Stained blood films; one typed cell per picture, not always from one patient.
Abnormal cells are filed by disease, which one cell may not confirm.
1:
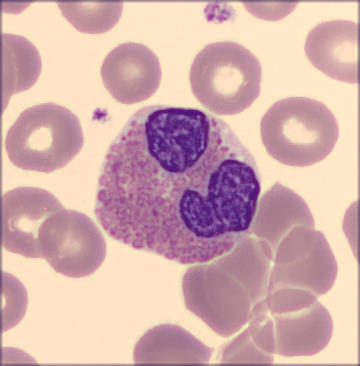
Eosinophil.
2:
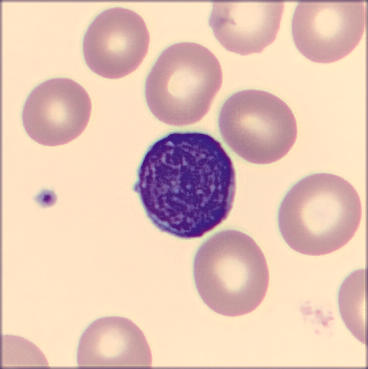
Lymphoblast.
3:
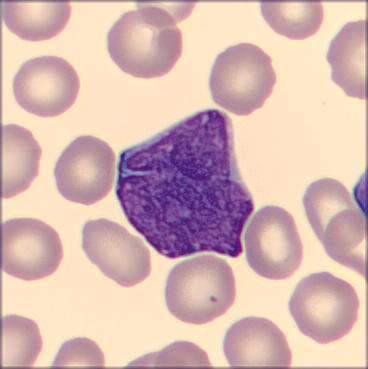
Follicular lymphoma cell.
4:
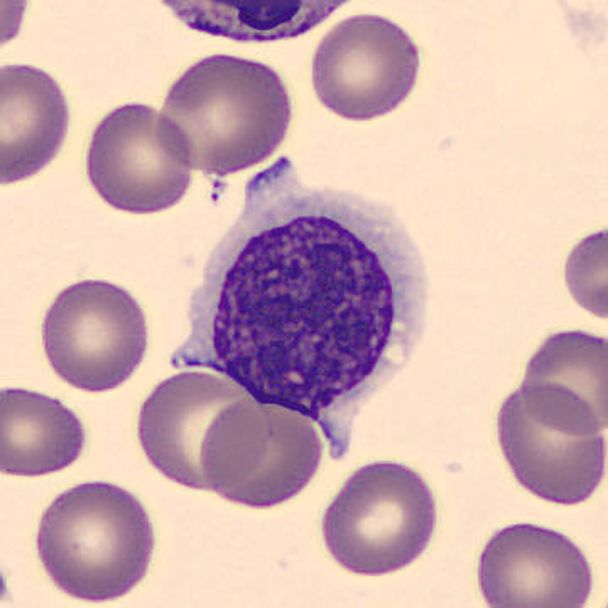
Marginal zone lymphoma cell.